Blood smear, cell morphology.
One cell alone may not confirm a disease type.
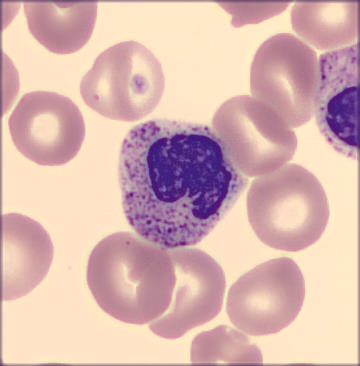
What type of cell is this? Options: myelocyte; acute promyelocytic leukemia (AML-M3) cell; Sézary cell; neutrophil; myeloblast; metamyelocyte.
Neutrophil.